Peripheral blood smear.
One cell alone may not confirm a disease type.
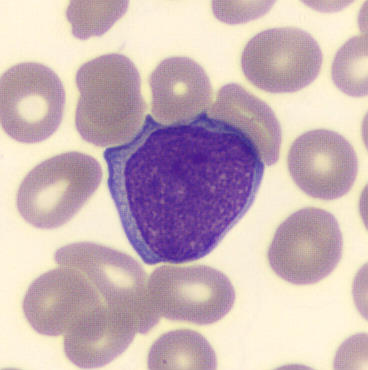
Classified as an undifferentiated blast.